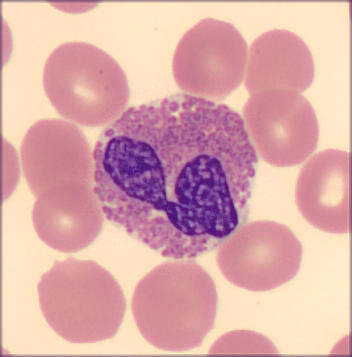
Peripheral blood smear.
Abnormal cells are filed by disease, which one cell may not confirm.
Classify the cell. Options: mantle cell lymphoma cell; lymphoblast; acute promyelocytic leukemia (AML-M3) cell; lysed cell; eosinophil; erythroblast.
This is an eosinophil.